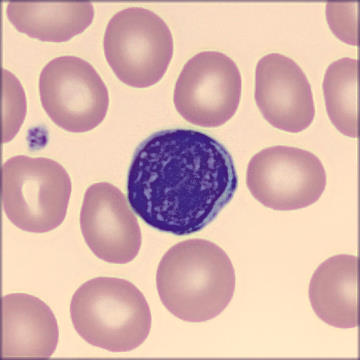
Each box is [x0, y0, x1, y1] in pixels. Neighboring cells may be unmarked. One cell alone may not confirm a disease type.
Blood smear, cell morphology.
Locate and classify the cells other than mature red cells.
Chronic lymphocytic leukemia cell: [125, 126, 238, 236]